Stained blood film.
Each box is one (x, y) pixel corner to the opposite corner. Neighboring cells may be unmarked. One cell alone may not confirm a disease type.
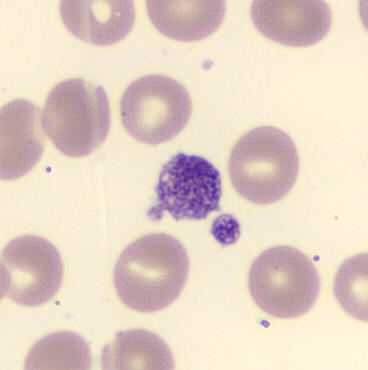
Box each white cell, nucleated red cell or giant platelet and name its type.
Giant platelet: (148, 153) to (223, 221)